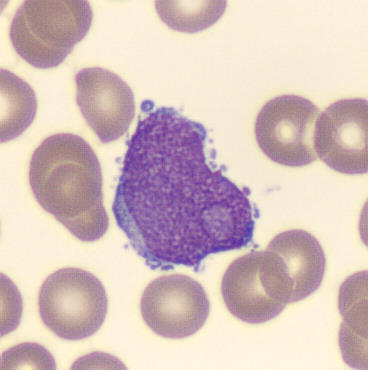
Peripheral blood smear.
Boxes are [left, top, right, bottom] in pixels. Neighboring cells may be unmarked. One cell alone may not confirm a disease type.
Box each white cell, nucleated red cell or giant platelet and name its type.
Undifferentiated blast: [107, 104, 259, 274]